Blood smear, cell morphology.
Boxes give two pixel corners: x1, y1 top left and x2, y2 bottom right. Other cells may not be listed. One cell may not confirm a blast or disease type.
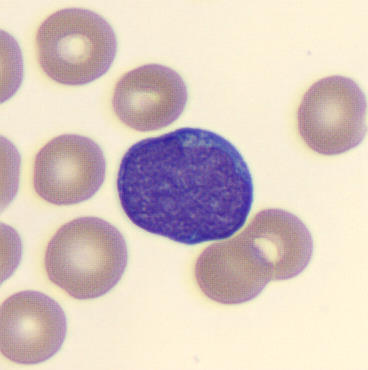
Undifferentiated blast: x1=114 y1=123 x2=257 y2=248